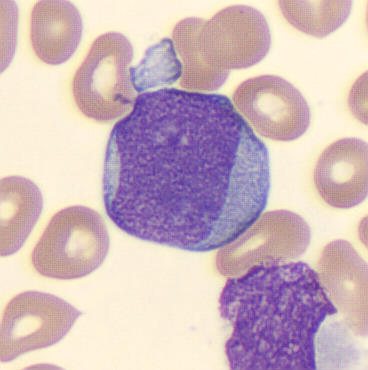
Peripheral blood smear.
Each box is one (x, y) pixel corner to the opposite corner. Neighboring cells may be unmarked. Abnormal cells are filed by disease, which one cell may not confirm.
Myeloblast: (97, 85) to (271, 256)